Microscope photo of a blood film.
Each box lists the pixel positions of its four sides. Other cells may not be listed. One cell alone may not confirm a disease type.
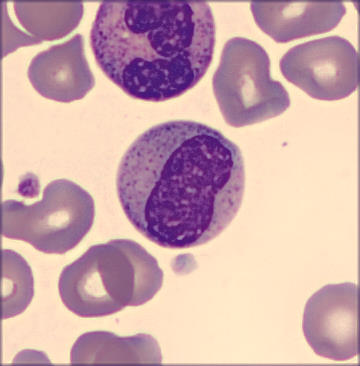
Metamyelocyte: left=114, top=118, right=248, bottom=250